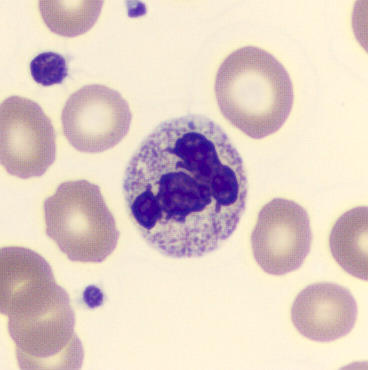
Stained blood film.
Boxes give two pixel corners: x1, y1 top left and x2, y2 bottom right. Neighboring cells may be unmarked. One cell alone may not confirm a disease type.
x1=122 y1=112 x2=252 y2=261: neutrophil